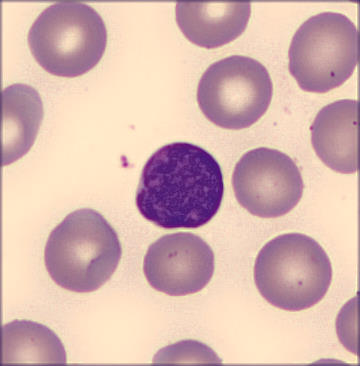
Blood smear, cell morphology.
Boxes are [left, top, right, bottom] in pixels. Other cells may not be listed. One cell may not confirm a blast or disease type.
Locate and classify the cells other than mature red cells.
Follicular lymphoma cell: [134, 139, 225, 230]